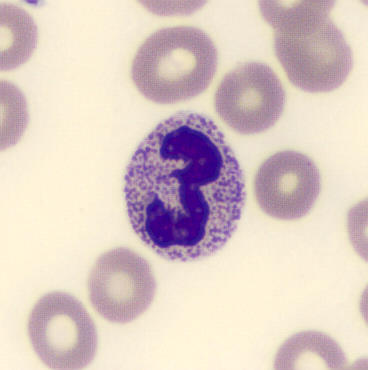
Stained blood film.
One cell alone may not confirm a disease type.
Neutrophil.